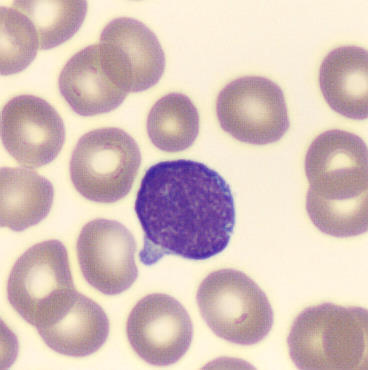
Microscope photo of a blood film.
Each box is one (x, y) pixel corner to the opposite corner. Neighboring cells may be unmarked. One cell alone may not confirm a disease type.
(133, 155) to (241, 264): lymphoblast